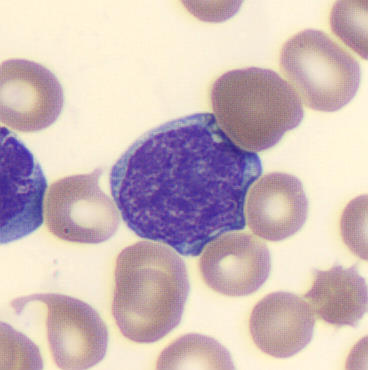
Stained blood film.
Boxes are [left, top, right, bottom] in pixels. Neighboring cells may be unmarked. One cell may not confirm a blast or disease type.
Mantle cell lymphoma cell: [106, 107, 263, 257]